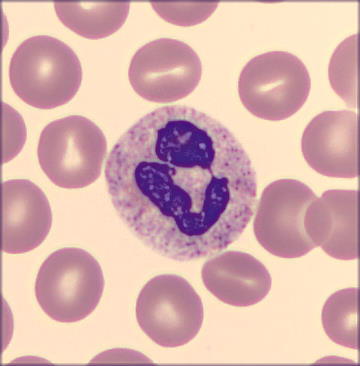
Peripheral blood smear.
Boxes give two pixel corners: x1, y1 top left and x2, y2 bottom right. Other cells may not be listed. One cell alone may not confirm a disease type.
Neutrophil: x1=103 y1=102 x2=255 y2=261